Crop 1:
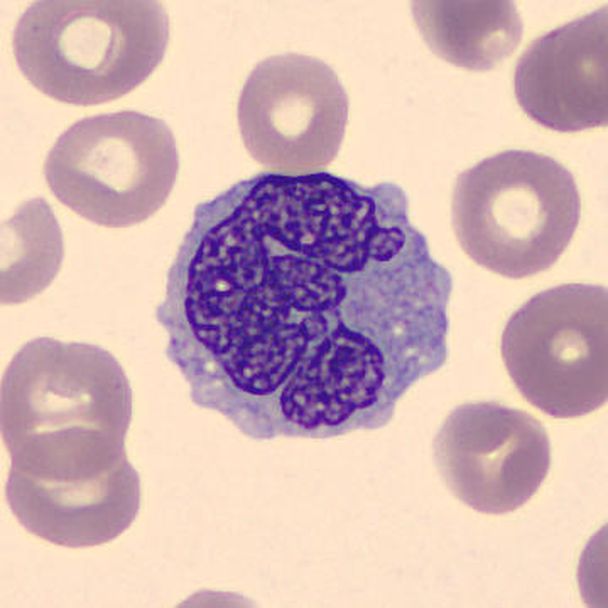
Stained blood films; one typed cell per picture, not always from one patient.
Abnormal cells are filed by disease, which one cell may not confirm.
Monocyte.
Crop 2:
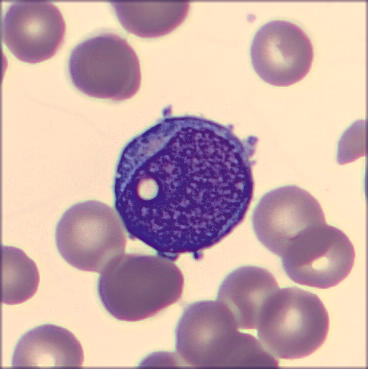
Lymphoblast.
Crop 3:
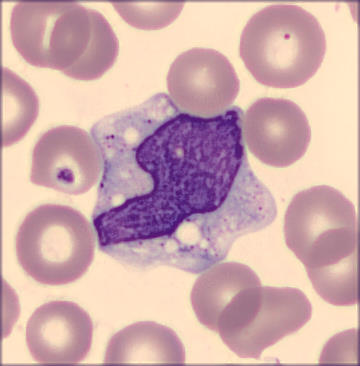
Monocyte.
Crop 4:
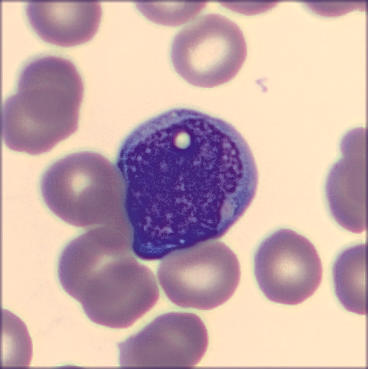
Lymphoblast.